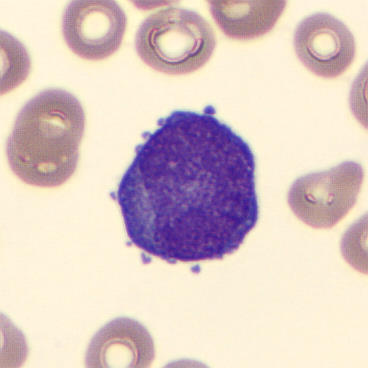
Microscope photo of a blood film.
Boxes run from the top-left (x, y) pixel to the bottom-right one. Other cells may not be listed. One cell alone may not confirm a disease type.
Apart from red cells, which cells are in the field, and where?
Acute promyelocytic leukemia (AML-M3) cell: (112, 105) to (263, 266)